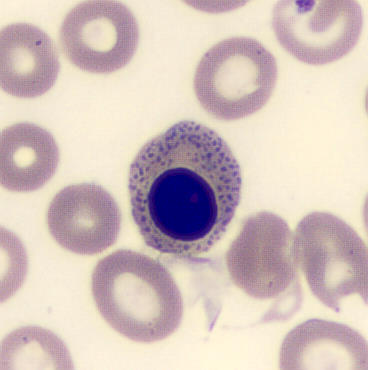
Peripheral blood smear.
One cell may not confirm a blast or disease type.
Erythroblast.